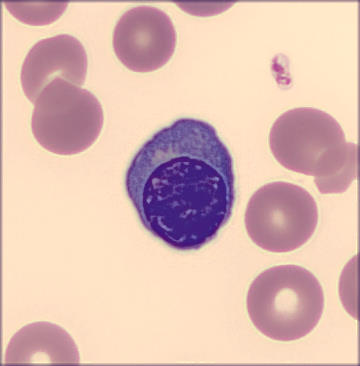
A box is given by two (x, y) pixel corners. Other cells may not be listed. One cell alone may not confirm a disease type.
Stained blood film.
(124, 116)-(237, 252): erythroblast